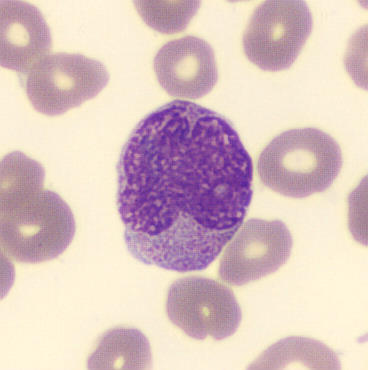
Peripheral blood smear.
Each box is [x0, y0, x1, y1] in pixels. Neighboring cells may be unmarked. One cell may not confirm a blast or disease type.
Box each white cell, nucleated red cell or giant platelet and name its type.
Acute promyelocytic leukemia (AML-M3) cell: [112, 100, 255, 273]